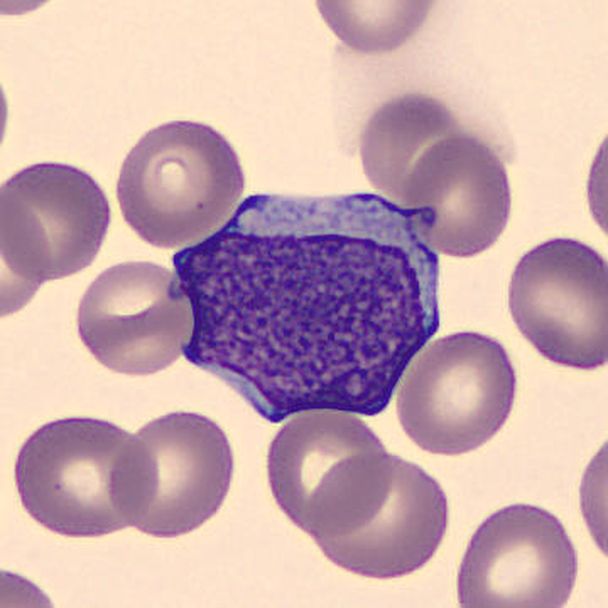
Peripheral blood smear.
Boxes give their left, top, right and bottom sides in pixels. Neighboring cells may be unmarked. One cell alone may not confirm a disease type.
Myeloblast: left=172, top=189, right=440, bottom=426